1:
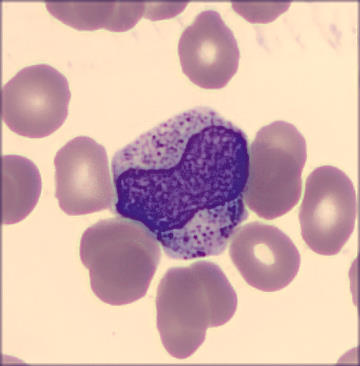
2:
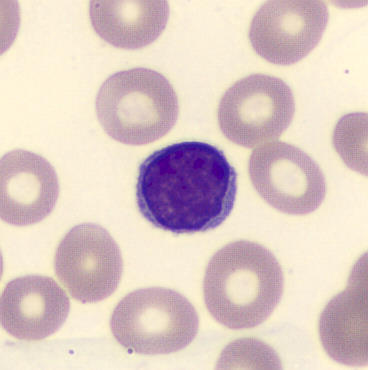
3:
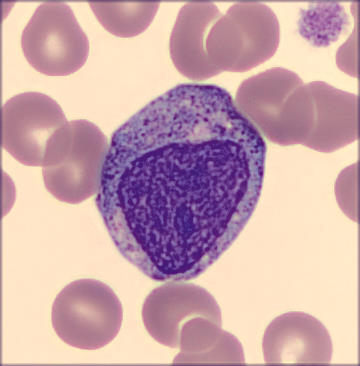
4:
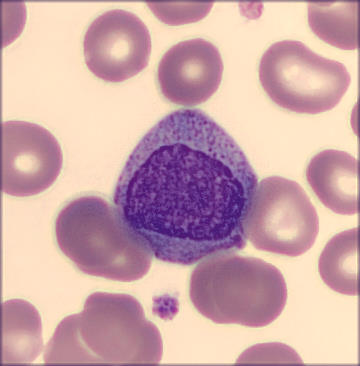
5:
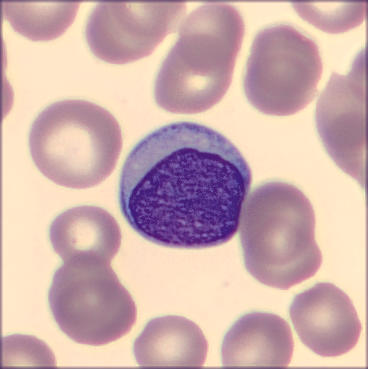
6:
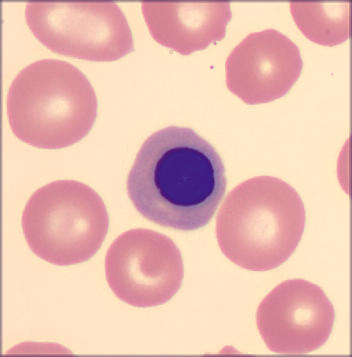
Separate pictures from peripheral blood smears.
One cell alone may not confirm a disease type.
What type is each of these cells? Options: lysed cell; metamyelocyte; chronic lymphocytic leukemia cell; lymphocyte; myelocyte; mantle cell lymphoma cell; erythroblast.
1: metamyelocyte
2: lymphocyte
3: myelocyte
4: myelocyte
5: lymphocyte
6: erythroblast